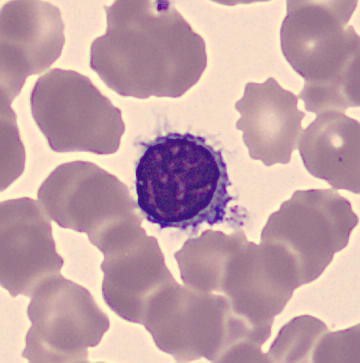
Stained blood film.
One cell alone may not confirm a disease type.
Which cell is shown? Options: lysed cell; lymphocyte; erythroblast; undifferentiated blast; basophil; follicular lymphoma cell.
The cell is a lymphocyte.